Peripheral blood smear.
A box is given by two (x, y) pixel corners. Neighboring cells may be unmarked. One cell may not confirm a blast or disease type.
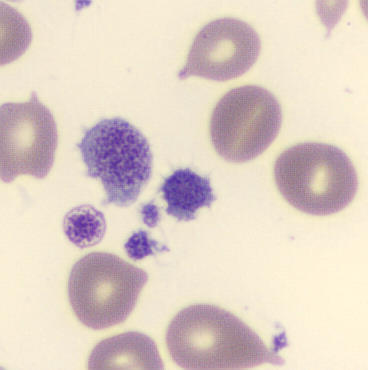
(77, 116)-(153, 205): giant platelet